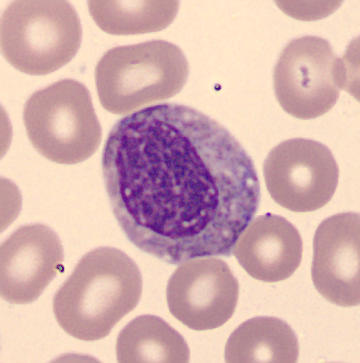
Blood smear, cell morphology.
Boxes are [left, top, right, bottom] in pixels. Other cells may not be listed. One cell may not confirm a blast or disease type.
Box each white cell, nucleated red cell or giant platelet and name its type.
Myelocyte: [99, 102, 260, 265]